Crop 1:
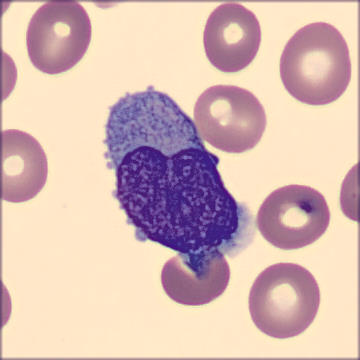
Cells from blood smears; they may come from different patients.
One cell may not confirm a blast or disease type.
Acute promyelocytic leukemia (AML-M3) cell.
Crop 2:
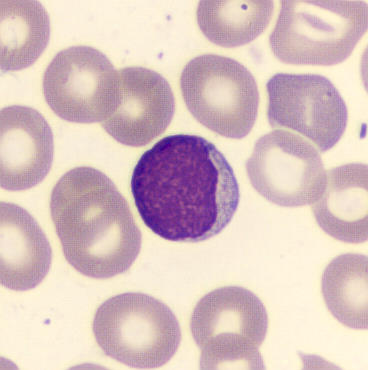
Lymphocyte.
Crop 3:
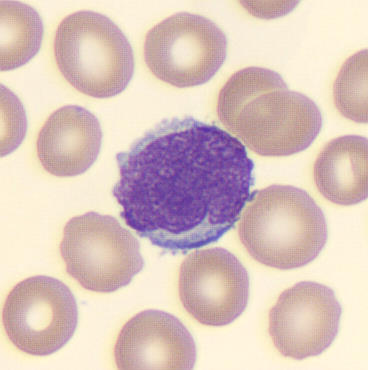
Mantle cell lymphoma cell.
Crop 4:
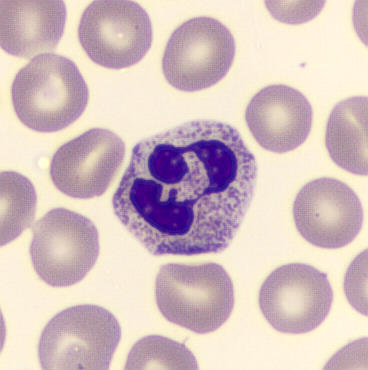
Neutrophil.
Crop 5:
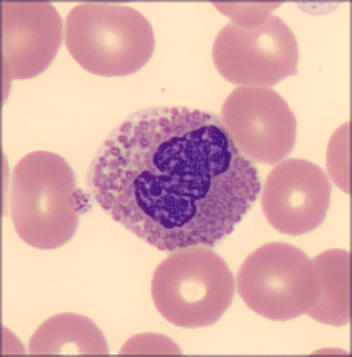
Eosinophil.
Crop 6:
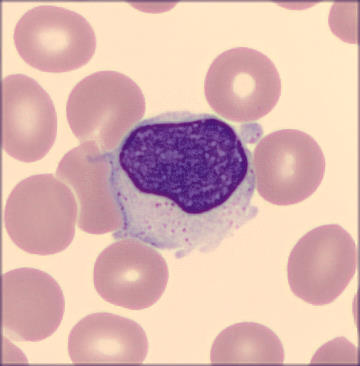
Large granular lymphocyte.